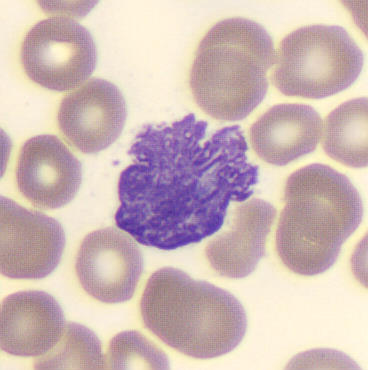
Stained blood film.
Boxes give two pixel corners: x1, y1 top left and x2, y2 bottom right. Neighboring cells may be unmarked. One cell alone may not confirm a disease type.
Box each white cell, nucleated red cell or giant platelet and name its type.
Lysed cell: x1=111 y1=108 x2=259 y2=252